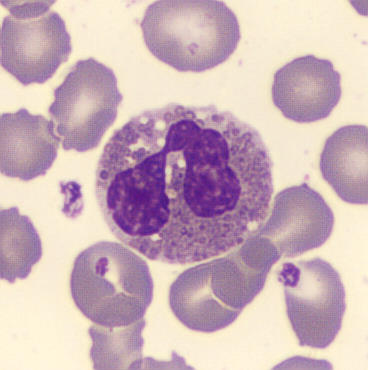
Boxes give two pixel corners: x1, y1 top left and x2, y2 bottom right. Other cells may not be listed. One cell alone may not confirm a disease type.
Stained blood film.
Eosinophil: x1=93 y1=98 x2=272 y2=266